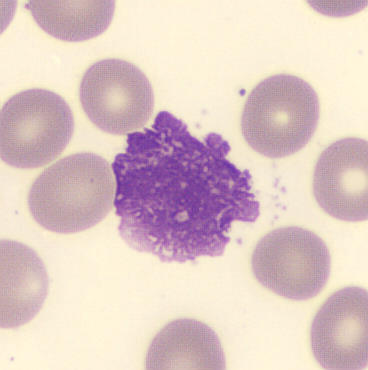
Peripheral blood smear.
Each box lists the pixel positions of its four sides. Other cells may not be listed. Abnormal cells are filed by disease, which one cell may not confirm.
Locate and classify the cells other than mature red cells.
Lysed cell: left=106, top=110, right=257, bottom=266